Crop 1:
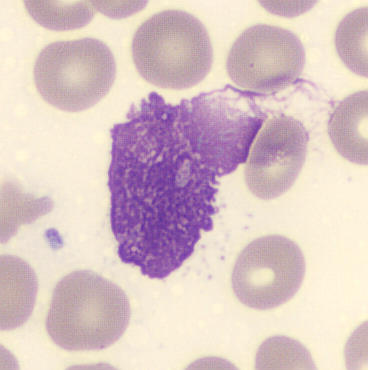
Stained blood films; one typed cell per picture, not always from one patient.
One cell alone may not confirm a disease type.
Lysed cell.
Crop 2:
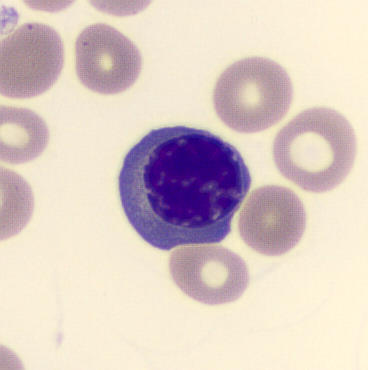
Erythroblast.
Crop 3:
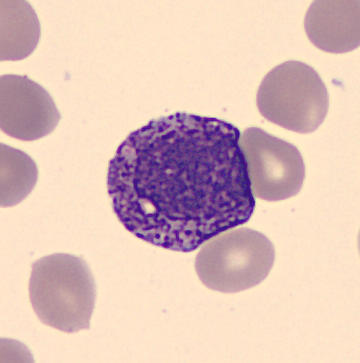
Myelocyte.
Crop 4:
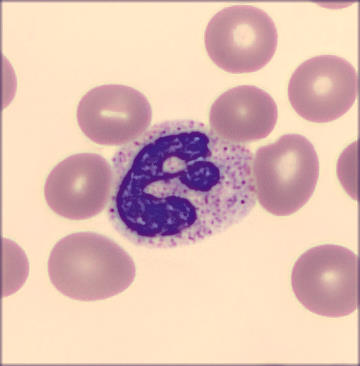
Neutrophil.